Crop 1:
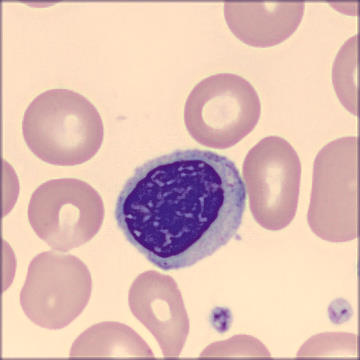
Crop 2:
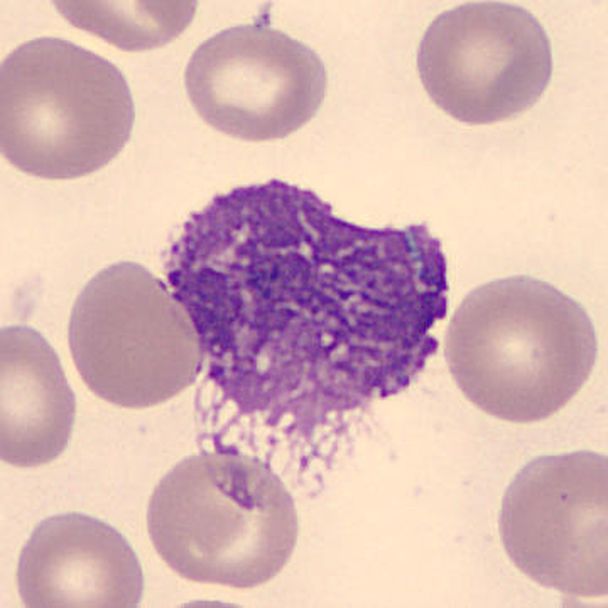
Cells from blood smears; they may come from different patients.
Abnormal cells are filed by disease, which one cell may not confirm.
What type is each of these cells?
Crop 1: large granular lymphocyte
Crop 2: lysed cell